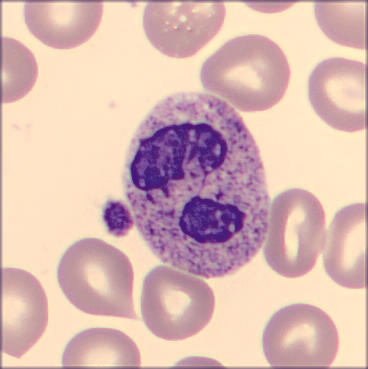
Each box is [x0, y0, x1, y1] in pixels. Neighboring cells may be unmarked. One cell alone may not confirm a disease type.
Blood smear, cell morphology.
Neutrophil: [123, 88, 270, 282]